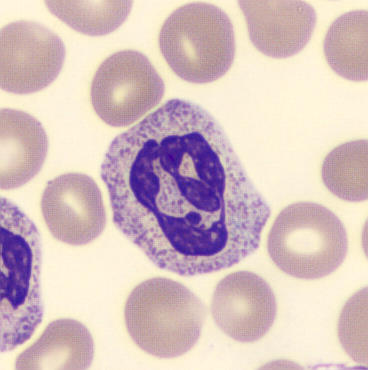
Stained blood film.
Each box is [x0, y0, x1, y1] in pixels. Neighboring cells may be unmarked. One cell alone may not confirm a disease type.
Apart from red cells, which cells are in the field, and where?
Neutrophil: [0, 198, 50, 345]
Neutrophil: [96, 97, 269, 279]